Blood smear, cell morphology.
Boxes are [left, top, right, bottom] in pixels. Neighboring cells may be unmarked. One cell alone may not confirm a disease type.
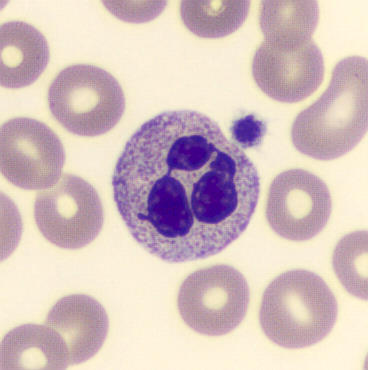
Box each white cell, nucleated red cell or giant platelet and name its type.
Neutrophil: [110, 108, 262, 265]